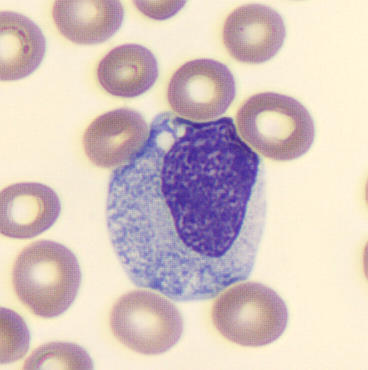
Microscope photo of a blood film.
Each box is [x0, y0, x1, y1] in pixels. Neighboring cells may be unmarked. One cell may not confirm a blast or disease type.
Hyperbasophilic/activated lymphocyte: [99, 106, 269, 303]